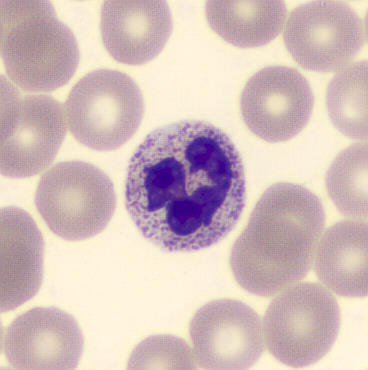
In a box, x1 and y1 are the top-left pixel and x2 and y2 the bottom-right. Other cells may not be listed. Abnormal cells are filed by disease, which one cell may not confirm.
Blood smear, cell morphology.
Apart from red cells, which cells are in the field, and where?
Neutrophil: x1=122 y1=118 x2=249 y2=254